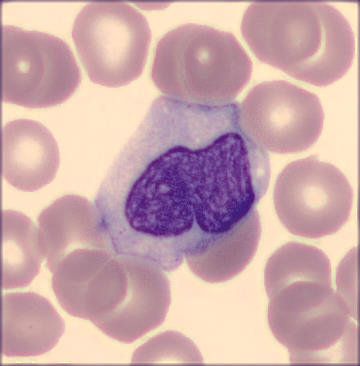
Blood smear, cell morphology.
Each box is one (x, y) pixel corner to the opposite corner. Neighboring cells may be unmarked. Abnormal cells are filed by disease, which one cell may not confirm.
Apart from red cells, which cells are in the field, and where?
Monocyte: (92, 95) to (270, 280)